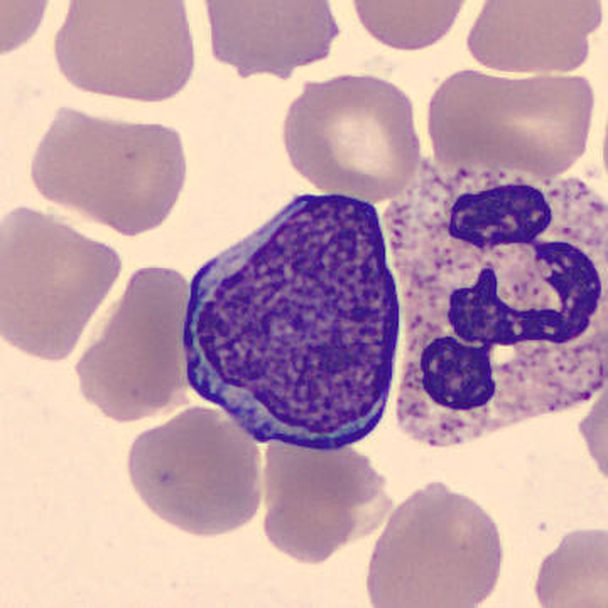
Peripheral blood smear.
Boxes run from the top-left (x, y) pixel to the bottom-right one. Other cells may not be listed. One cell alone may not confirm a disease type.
(180, 166) to (396, 454): hyperbasophilic/activated lymphocyte
(389, 155) to (607, 451): neutrophil